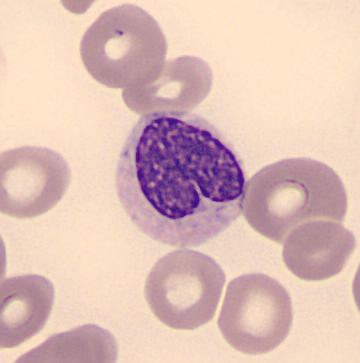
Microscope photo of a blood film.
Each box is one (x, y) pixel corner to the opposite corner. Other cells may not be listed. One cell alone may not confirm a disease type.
(113, 108) to (246, 248): metamyelocyte